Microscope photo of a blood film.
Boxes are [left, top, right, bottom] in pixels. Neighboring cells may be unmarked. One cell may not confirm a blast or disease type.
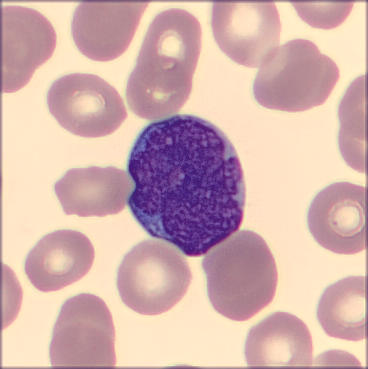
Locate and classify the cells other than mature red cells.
Lymphoblast: [124, 113, 247, 258]